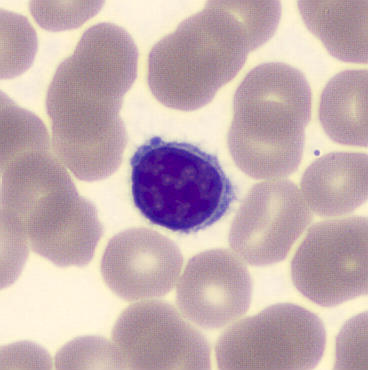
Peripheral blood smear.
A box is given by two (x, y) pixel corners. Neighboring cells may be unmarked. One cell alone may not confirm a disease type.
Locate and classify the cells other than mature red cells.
Lymphocyte: (128, 134)-(234, 234)